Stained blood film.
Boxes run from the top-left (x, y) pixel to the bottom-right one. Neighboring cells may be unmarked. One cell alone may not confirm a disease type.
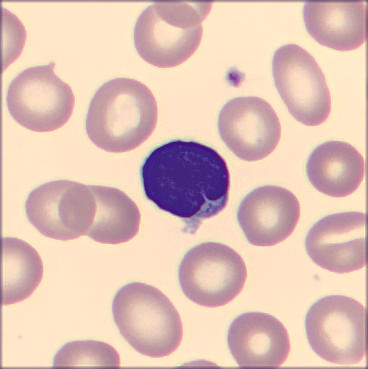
Sézary cell: (139, 136) to (230, 232)